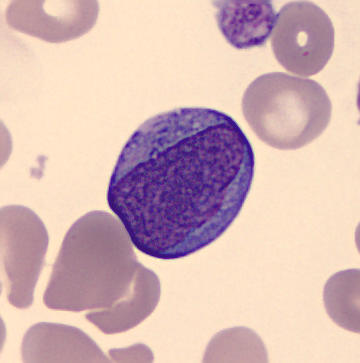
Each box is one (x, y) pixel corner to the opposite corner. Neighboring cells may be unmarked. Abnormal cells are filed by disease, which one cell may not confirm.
Microscope photo of a blood film.
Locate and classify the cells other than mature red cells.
Myeloblast: (105, 105) to (256, 260)